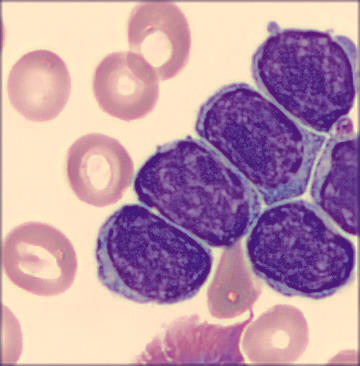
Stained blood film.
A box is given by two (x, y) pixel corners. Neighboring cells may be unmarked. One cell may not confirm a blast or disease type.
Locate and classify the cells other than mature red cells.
5 cells are marked: chronic lymphocytic leukemia cell (5).
Chronic lymphocytic leukemia cell: (92, 203)-(212, 306)
Chronic lymphocytic leukemia cell: (135, 135)-(255, 247)
Chronic lymphocytic leukemia cell: (190, 73)-(311, 177)
Chronic lymphocytic leukemia cell: (246, 198)-(356, 300)
Chronic lymphocytic leukemia cell: (250, 25)-(356, 131)